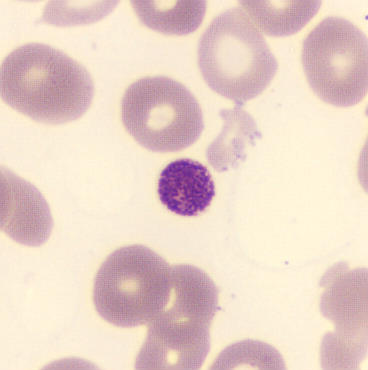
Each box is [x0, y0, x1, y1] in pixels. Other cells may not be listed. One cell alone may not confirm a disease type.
Blood smear, cell morphology.
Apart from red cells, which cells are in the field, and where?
Giant platelet: [155, 157, 216, 218]